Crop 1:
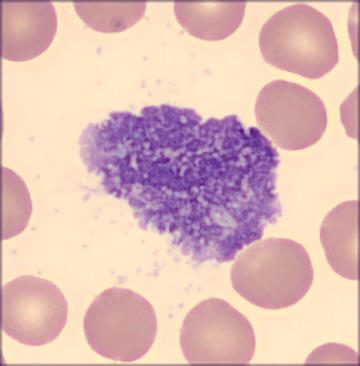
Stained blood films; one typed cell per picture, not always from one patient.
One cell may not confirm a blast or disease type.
Lysed cell.
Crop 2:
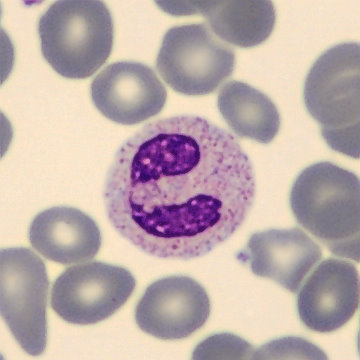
Neutrophil.
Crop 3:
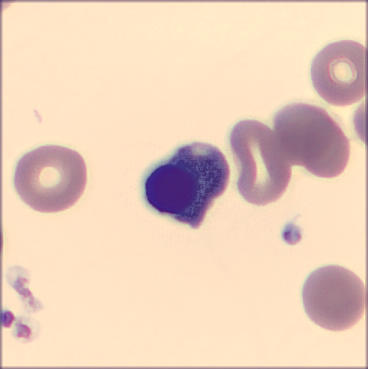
Erythroblast.
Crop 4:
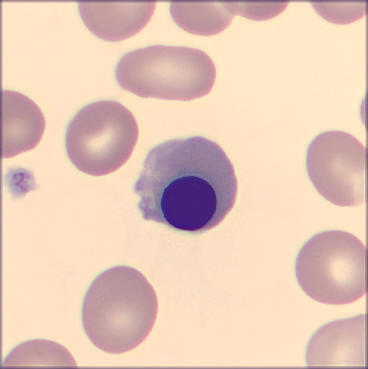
Erythroblast.